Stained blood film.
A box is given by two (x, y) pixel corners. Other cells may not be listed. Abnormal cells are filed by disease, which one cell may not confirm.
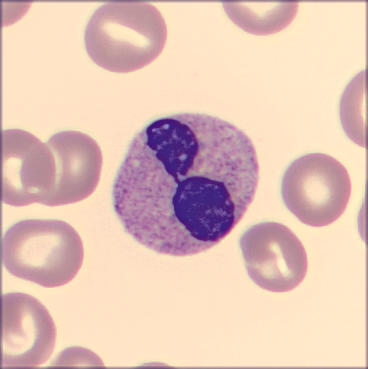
Neutrophil: (111, 111)-(258, 259)